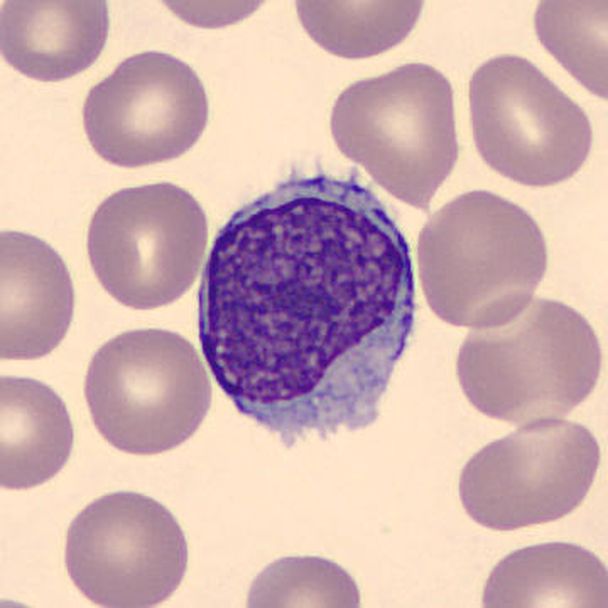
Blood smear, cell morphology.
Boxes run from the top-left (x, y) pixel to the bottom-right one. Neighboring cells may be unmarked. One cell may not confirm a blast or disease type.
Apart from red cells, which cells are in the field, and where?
Marginal zone lymphoma cell: (194, 171) to (422, 442)